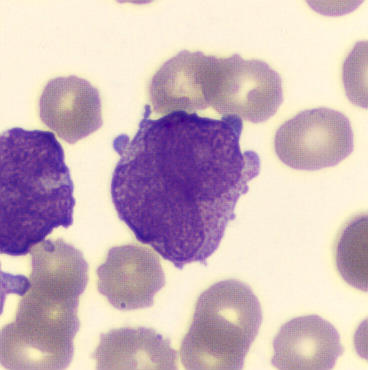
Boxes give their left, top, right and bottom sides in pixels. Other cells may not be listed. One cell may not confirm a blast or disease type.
Stained blood film.
Acute promyelocytic leukemia (AML-M3) cell: left=107, top=107, right=258, bottom=268